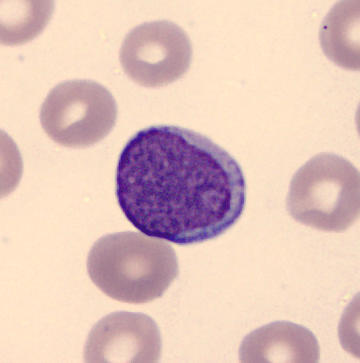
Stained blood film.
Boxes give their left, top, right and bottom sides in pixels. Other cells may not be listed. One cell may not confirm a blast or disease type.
left=111, top=122, right=247, bottom=247: lymphoblast